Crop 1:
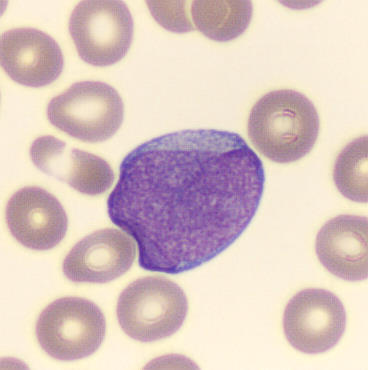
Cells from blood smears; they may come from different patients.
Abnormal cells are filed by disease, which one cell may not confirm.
Undifferentiated blast.
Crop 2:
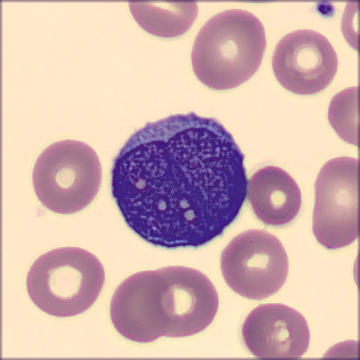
Acute promyelocytic leukemia (AML-M3) cell.
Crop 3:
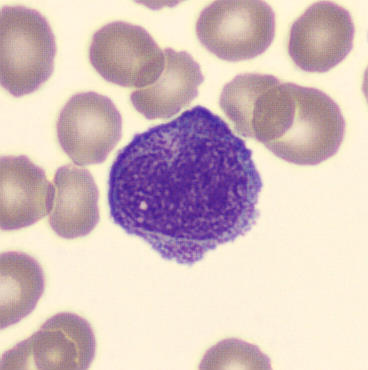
Myeloblast.
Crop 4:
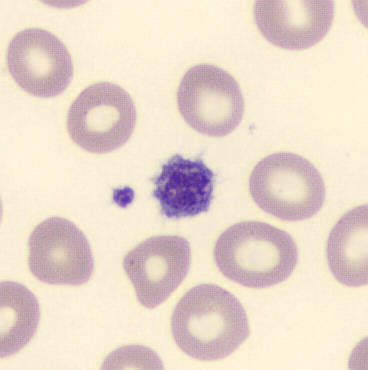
Giant platelet.